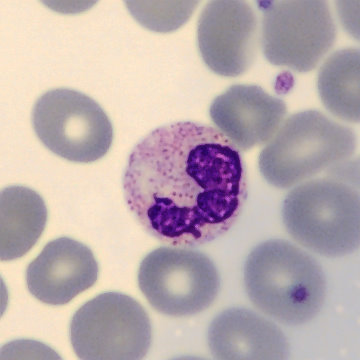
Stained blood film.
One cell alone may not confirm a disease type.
The cell is a neutrophil.